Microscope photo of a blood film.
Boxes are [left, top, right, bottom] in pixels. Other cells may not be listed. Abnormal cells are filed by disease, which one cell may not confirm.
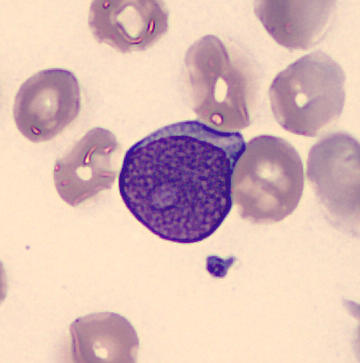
[118, 118, 246, 244]: myeloblast